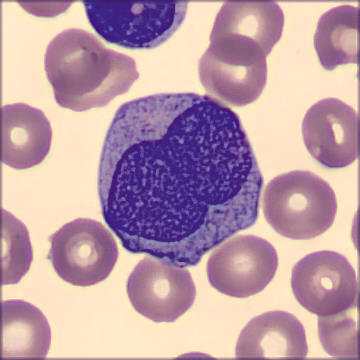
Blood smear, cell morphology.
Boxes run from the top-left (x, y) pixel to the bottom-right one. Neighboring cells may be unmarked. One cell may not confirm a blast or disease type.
Acute promyelocytic leukemia (AML-M3) cell: (94, 88) to (263, 268)